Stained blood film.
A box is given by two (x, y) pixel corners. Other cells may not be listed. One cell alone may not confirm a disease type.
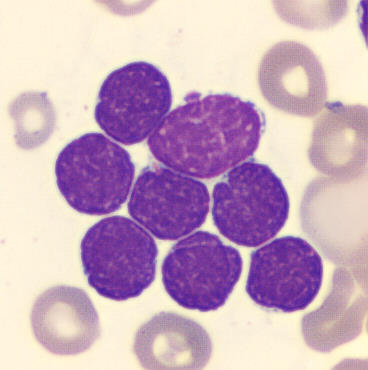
7 cells are marked: follicular lymphoma cell (6) and lysed cell (1).
Follicular lymphoma cell: (47, 125)-(132, 219)
Follicular lymphoma cell: (69, 212)-(159, 301)
Follicular lymphoma cell: (94, 59)-(171, 144)
Follicular lymphoma cell: (129, 159)-(210, 242)
Lysed cell: (149, 89)-(267, 179)
Follicular lymphoma cell: (159, 230)-(241, 311)
Follicular lymphoma cell: (244, 221)-(321, 320)